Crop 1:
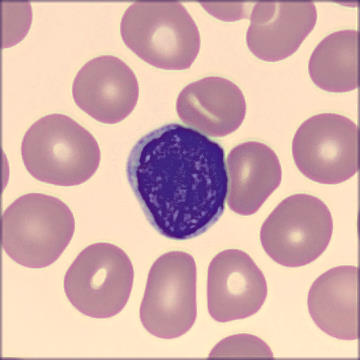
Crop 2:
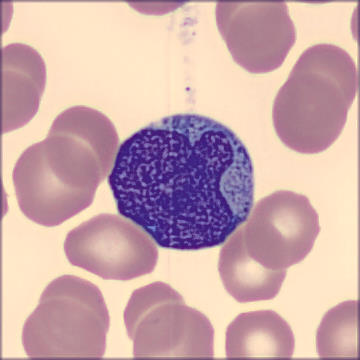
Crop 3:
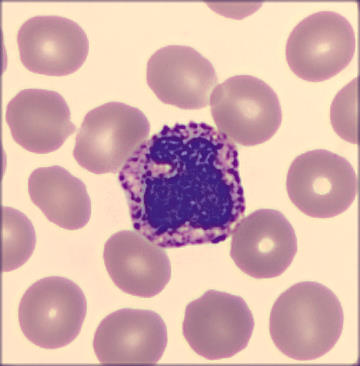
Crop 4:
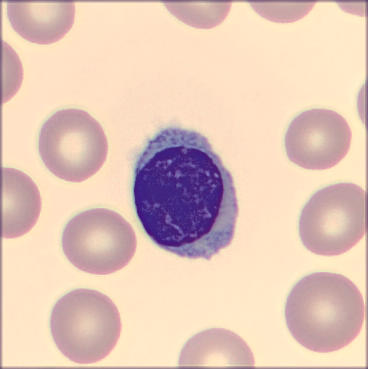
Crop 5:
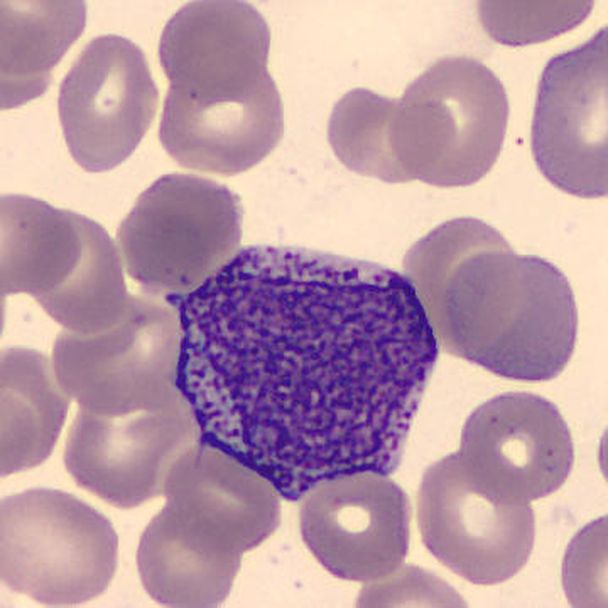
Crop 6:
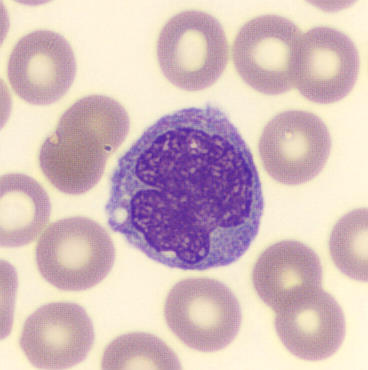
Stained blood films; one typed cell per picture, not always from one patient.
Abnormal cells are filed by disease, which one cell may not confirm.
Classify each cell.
Crop 1: chronic lymphocytic leukemia cell
Crop 2: myeloblast
Crop 3: basophil
Crop 4: chronic lymphocytic leukemia cell
Crop 5: promyelocyte
Crop 6: monocyte